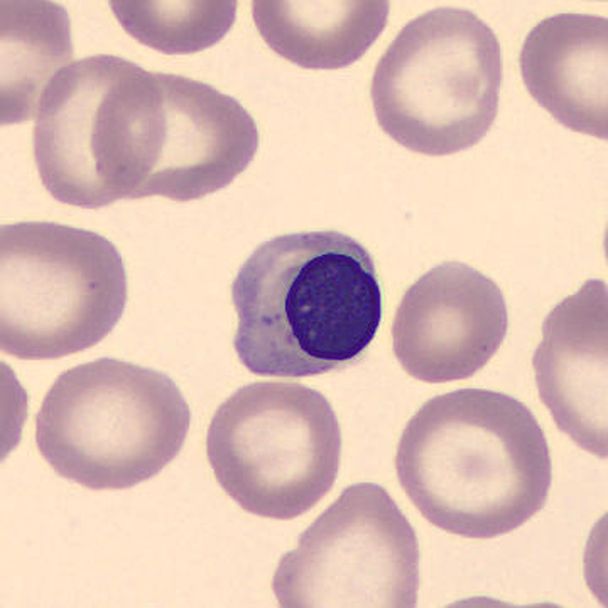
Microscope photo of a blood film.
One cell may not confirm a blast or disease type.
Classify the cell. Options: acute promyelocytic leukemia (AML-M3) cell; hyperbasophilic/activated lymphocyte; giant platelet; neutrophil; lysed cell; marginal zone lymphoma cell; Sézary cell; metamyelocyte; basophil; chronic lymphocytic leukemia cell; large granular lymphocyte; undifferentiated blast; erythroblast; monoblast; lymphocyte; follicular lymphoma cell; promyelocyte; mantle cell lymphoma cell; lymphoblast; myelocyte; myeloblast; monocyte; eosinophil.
Erythroblast.